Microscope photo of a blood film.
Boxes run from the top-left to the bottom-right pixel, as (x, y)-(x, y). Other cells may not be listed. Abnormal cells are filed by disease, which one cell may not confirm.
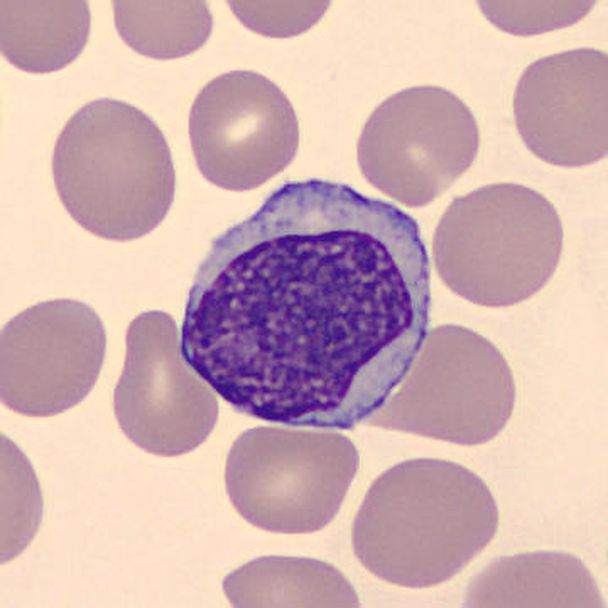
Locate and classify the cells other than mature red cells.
Marginal zone lymphoma cell: (181, 174)-(434, 429)